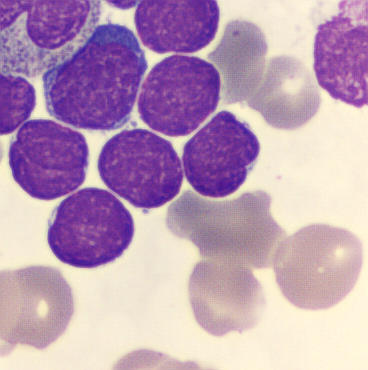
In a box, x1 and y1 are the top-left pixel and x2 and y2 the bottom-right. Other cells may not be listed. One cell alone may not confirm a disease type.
Stained blood film.
x1=0 y1=111 x2=88 y2=191: follicular lymphoma cell
x1=26 y1=199 x2=142 y2=274: follicular lymphoma cell
x1=44 y1=24 x2=148 y2=131: follicular lymphoma cell
x1=142 y1=63 x2=224 y2=121: follicular lymphoma cell
x1=182 y1=114 x2=240 y2=224: follicular lymphoma cell
5 cells are marked: follicular lymphoma cell (5).